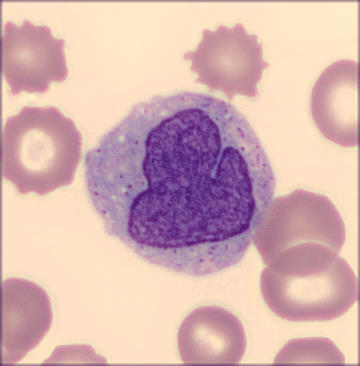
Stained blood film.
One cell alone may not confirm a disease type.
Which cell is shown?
The cell is a monocyte.